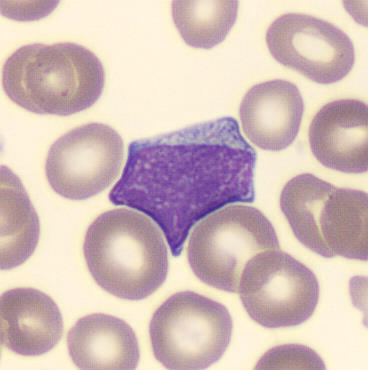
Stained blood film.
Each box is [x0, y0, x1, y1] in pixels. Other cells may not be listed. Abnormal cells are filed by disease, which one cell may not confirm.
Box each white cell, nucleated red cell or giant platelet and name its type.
Undifferentiated blast: [109, 112, 258, 255]